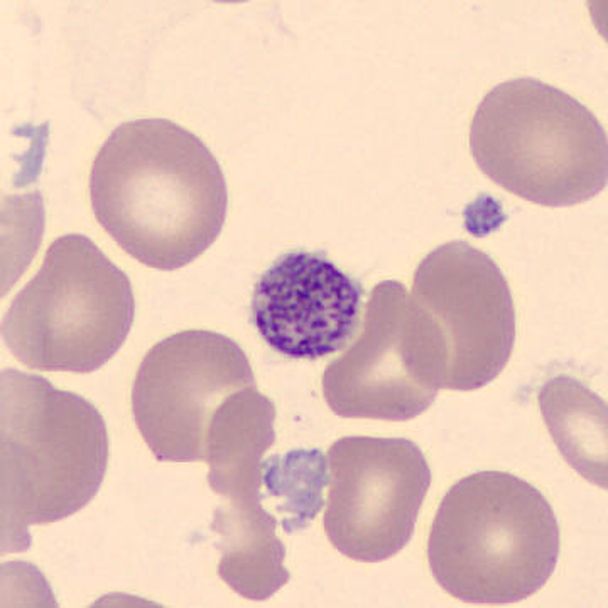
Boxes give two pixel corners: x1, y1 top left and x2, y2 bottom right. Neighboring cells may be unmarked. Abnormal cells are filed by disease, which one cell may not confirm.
Blood smear, cell morphology.
Giant platelet: x1=251 y1=252 x2=363 y2=358